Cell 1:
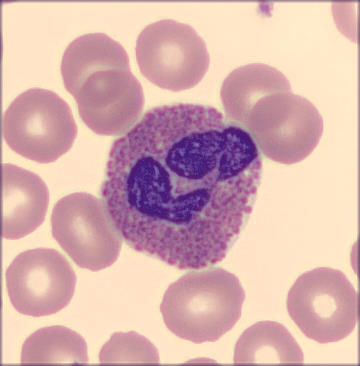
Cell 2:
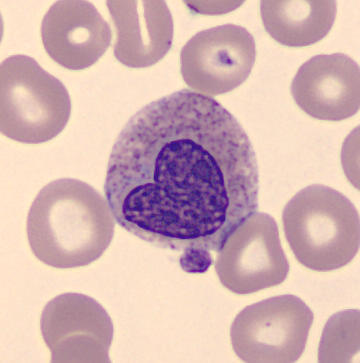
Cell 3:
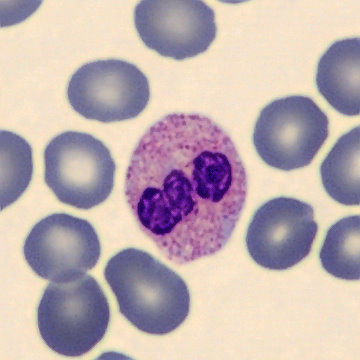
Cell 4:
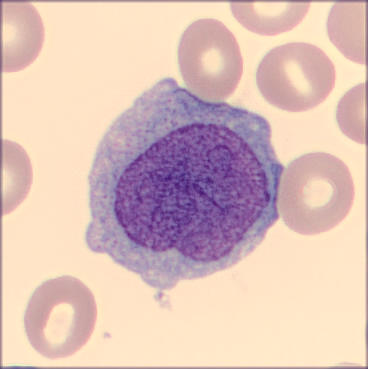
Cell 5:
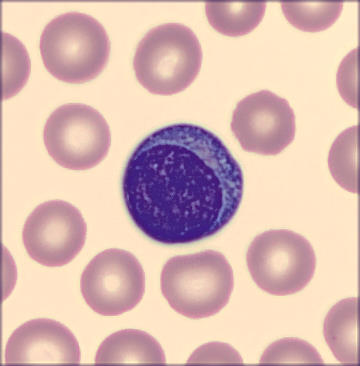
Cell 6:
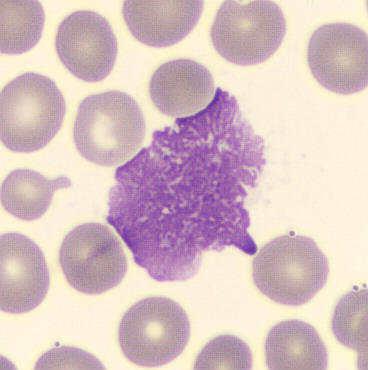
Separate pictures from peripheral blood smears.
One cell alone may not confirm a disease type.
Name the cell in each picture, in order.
Cell 1: eosinophil
Cell 2: metamyelocyte
Cell 3: neutrophil
Cell 4: monoblast
Cell 5: hyperbasophilic/activated lymphocyte
Cell 6: lysed cell